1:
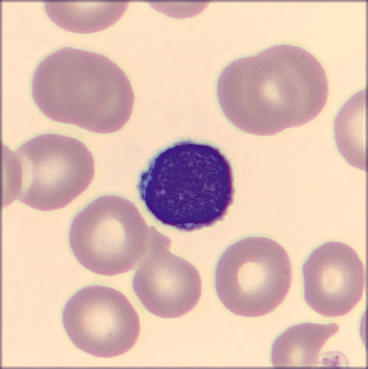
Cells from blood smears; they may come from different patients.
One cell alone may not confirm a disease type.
Chronic lymphocytic leukemia cell.
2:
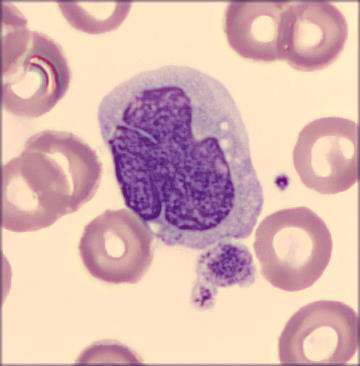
Monocyte.